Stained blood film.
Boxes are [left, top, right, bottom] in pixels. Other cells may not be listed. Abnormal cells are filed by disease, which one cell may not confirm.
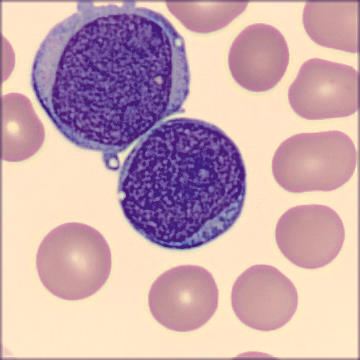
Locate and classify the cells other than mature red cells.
Undifferentiated blast: [29, 2, 192, 155]
Undifferentiated blast: [116, 116, 250, 253]